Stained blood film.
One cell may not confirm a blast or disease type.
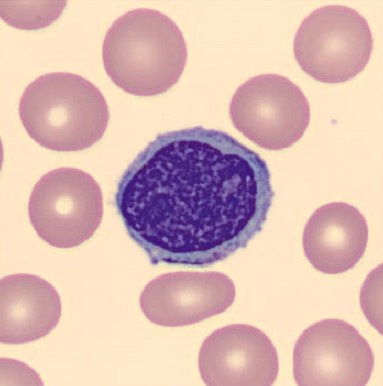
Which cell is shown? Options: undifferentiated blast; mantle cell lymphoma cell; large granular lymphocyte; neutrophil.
Mantle cell lymphoma cell.